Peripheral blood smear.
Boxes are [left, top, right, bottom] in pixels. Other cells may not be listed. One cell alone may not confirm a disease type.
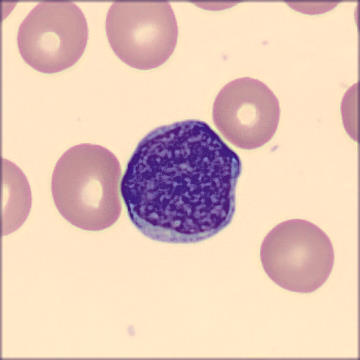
[120, 117, 243, 245]: undifferentiated blast